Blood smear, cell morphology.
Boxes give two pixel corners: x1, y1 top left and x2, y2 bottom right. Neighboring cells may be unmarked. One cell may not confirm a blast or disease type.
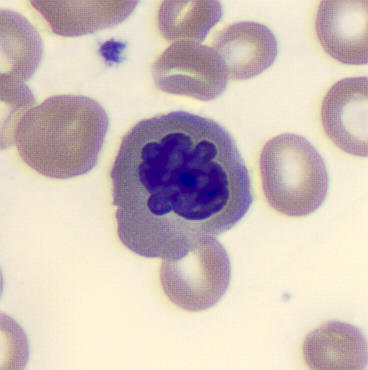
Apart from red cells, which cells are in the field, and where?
Erythroblast: x1=106 y1=106 x2=254 y2=261